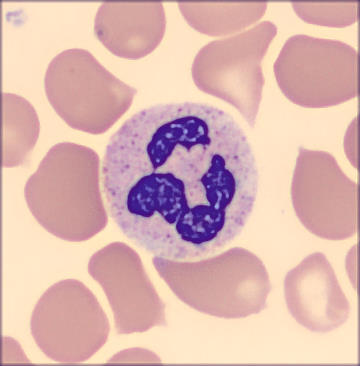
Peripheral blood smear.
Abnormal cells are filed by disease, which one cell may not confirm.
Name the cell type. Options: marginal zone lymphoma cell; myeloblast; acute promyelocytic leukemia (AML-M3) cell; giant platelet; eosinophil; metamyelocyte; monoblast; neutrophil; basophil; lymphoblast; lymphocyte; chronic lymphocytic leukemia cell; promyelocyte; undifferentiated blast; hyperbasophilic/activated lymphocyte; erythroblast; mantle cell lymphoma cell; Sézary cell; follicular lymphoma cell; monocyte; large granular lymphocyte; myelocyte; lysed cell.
The cell is a neutrophil.